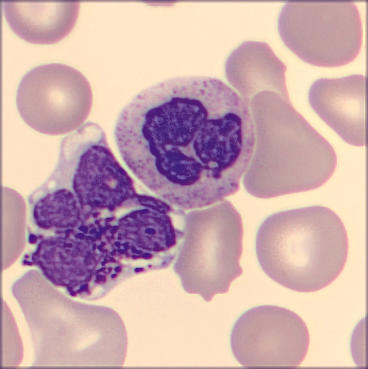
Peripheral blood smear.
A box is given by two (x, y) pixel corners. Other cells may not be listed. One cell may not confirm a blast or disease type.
Basophil: (21, 123)-(157, 275)
Neutrophil: (112, 72)-(255, 211)